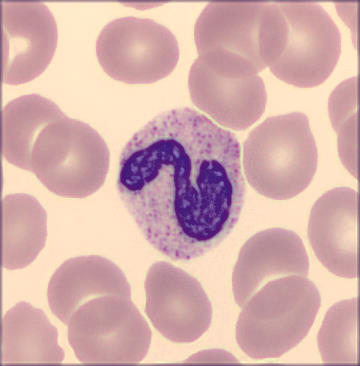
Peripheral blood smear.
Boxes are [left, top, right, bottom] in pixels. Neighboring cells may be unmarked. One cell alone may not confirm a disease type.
[115, 105, 246, 262]: neutrophil